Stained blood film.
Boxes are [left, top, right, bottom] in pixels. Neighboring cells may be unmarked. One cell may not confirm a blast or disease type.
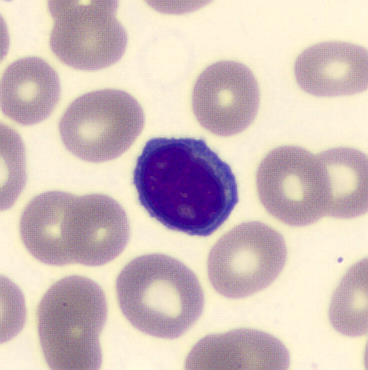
[131, 131, 242, 238]: lymphocyte